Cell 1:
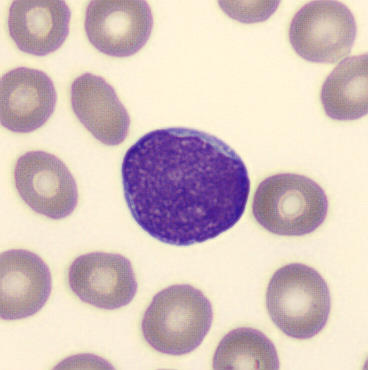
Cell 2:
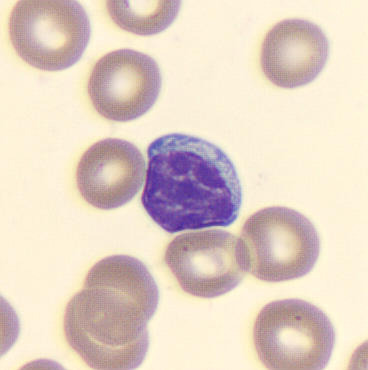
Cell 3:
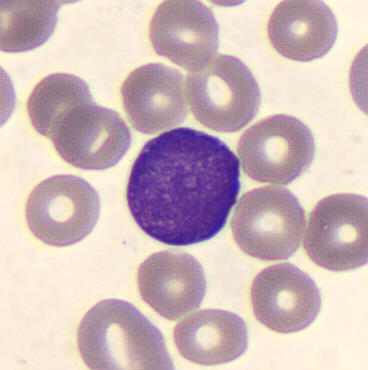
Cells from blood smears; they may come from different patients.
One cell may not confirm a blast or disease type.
Cell 1: lymphoblast
Cell 2: chronic lymphocytic leukemia cell
Cell 3: undifferentiated blast